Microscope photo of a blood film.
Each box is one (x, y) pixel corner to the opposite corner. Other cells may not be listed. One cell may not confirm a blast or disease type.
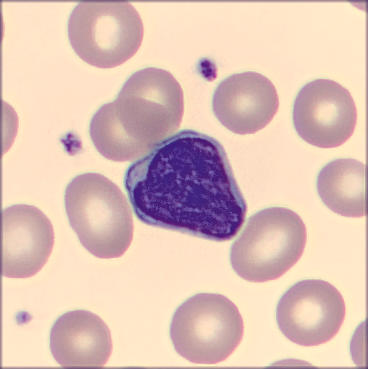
(123, 128) to (247, 241): chronic lymphocytic leukemia cell